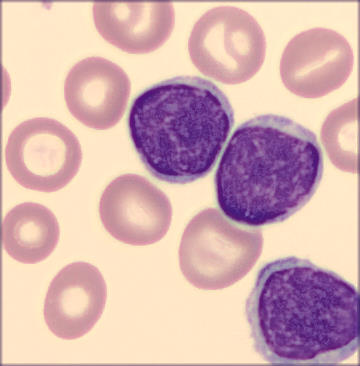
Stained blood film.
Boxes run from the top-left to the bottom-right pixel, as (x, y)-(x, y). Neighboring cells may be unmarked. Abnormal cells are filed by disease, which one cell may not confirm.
Chronic lymphocytic leukemia cell: (126, 73)-(233, 184)
Chronic lymphocytic leukemia cell: (213, 113)-(323, 227)
Chronic lymphocytic leukemia cell: (244, 251)-(358, 364)
3 cells are marked: chronic lymphocytic leukemia cell (3).